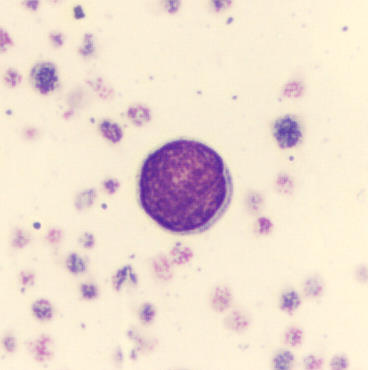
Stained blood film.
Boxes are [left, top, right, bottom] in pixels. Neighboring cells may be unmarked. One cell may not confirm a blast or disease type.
[135, 135, 234, 235]: Sézary cell